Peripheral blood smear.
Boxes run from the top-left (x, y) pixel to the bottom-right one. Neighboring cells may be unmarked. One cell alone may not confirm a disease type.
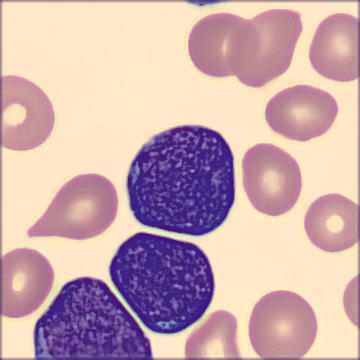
3 cells are marked: undifferentiated blast (3).
Undifferentiated blast: (20, 256) to (164, 360)
Undifferentiated blast: (109, 231) to (216, 334)
Undifferentiated blast: (125, 122) to (237, 237)